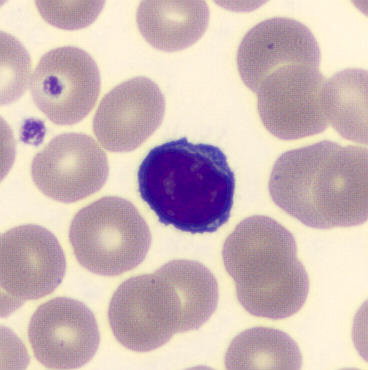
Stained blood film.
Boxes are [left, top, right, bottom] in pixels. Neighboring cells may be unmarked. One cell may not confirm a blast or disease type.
[136, 135, 238, 235]: lymphocyte